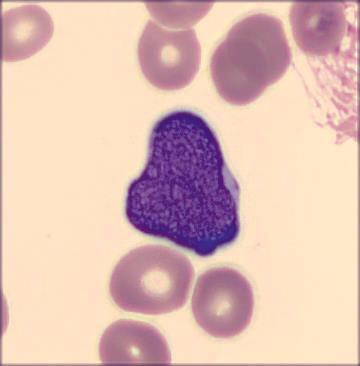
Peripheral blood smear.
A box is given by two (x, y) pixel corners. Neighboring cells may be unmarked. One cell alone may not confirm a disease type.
Lymphoblast: (122, 107)-(243, 256)